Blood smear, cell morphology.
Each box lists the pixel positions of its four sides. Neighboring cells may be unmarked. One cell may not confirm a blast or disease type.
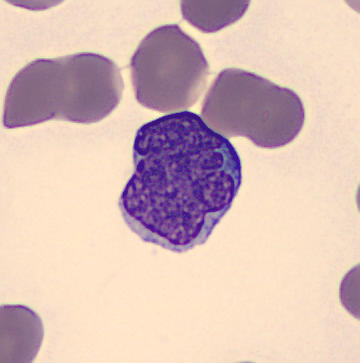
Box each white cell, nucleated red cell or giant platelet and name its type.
Lymphoblast: left=117, top=111, right=244, bottom=255